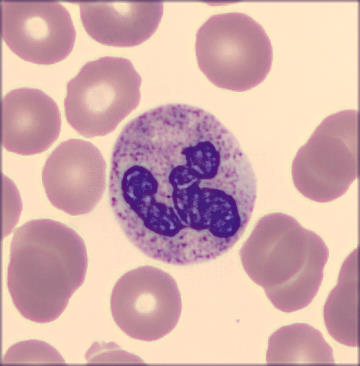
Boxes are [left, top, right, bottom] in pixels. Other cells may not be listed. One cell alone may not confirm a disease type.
Peripheral blood smear.
[107, 102, 257, 267]: neutrophil